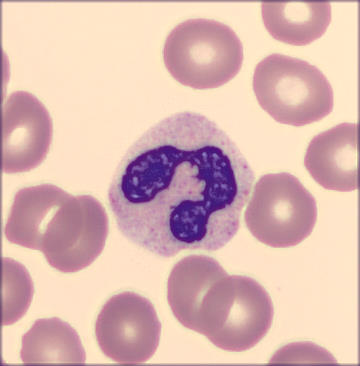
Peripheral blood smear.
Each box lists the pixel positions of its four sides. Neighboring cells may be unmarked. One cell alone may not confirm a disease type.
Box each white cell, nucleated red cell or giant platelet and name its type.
Neutrophil: left=107, top=111, right=253, bottom=258